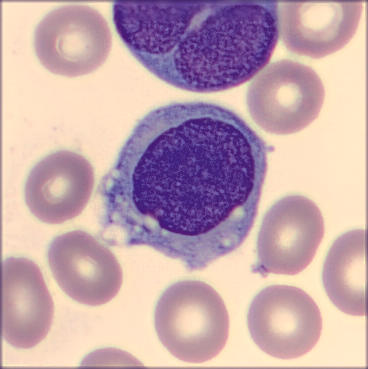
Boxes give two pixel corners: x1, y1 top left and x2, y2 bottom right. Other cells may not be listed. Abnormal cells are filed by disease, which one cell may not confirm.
Stained blood film.
x1=66 y1=0 x2=284 y2=86: monoblast
x1=96 y1=100 x2=268 y2=271: monoblast